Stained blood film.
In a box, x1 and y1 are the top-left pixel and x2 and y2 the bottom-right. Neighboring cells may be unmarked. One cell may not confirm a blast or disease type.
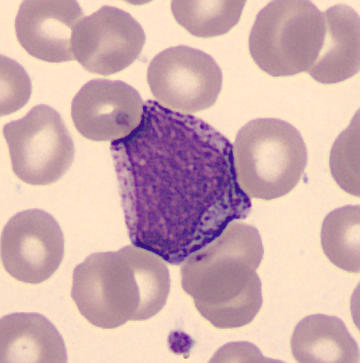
Myelocyte: x1=107 y1=98 x2=248 y2=266